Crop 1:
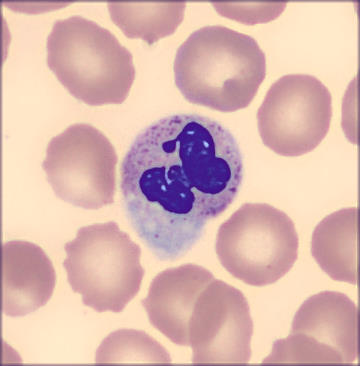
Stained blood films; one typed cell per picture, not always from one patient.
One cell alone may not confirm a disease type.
Neutrophil.
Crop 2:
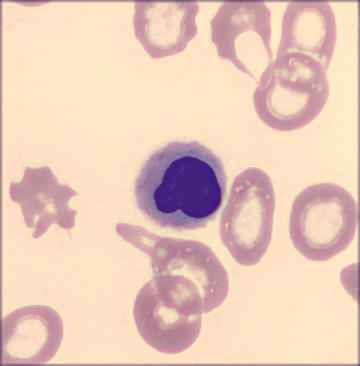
Erythroblast.
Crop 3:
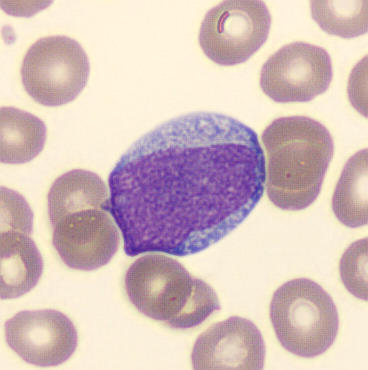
Monoblast.
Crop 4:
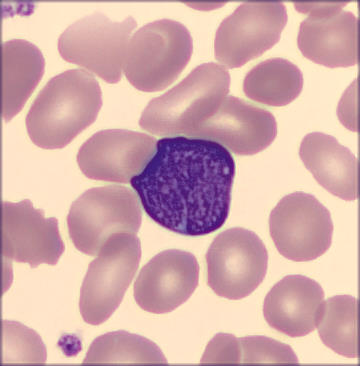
Lymphoblast.
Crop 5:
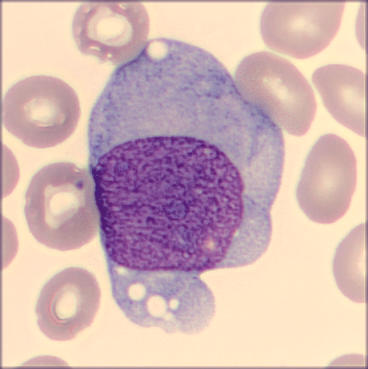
Monoblast.
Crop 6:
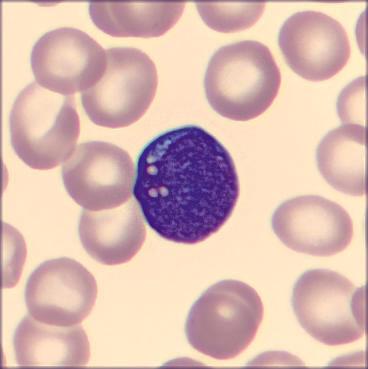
Lymphoblast.
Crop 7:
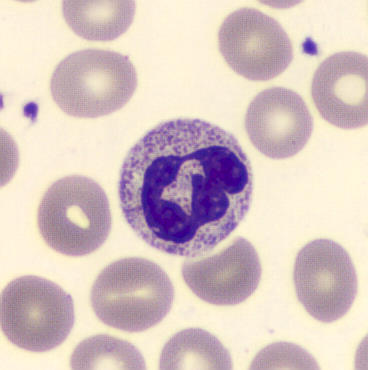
Neutrophil.
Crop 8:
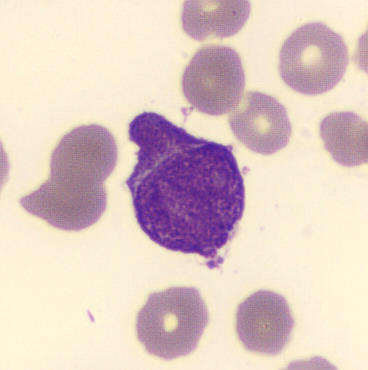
Acute promyelocytic leukemia (AML-M3) cell.